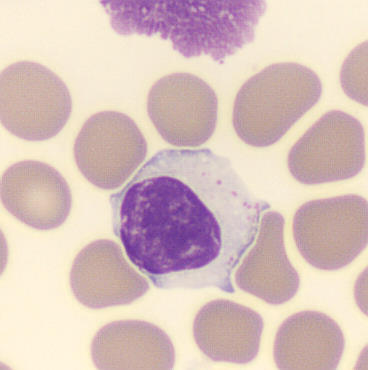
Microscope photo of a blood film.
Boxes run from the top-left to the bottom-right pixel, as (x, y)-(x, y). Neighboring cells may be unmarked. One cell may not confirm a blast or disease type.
Large granular lymphocyte: (91, 0)-(270, 63)
Large granular lymphocyte: (112, 143)-(258, 293)